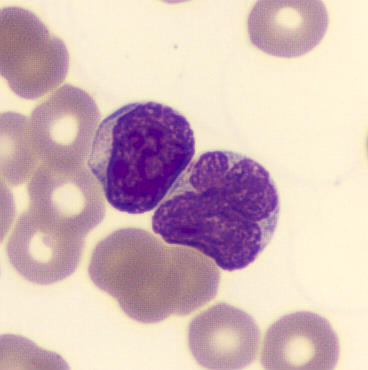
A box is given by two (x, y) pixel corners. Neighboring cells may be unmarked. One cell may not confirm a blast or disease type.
Blood smear, cell morphology.
Undifferentiated blast: (89, 98)-(197, 213)
Undifferentiated blast: (152, 146)-(282, 271)